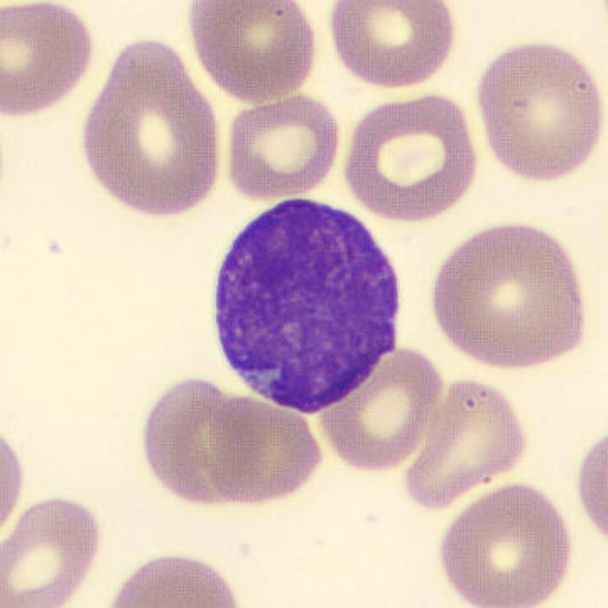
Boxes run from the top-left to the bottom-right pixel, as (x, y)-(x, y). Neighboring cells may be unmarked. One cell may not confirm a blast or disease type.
Stained blood film.
Undifferentiated blast: (209, 197)-(404, 416)